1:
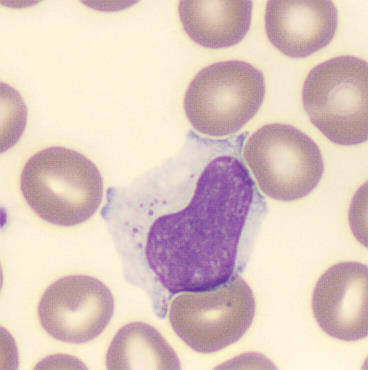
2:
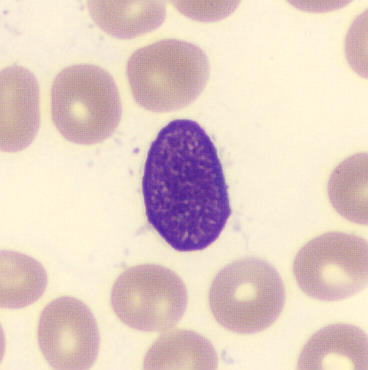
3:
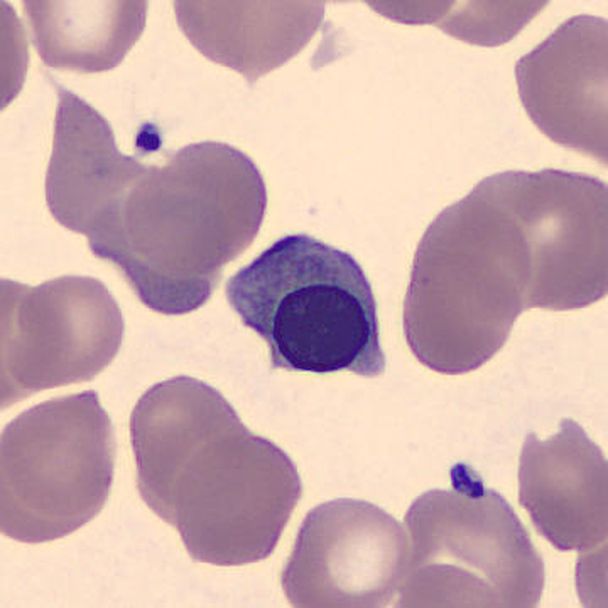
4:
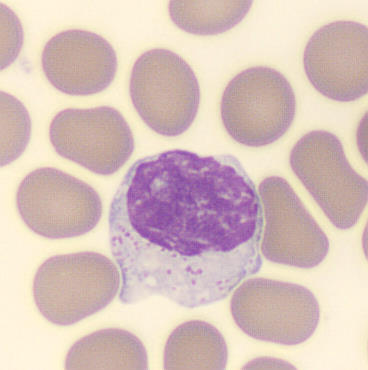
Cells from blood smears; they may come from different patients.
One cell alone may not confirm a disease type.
1: large granular lymphocyte
2: lysed cell
3: erythroblast
4: large granular lymphocyte